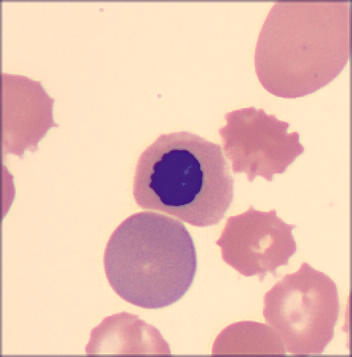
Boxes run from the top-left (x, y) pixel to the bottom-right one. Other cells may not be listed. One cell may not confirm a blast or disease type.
Microscope photo of a blood film.
(132, 129) to (232, 227): erythroblast